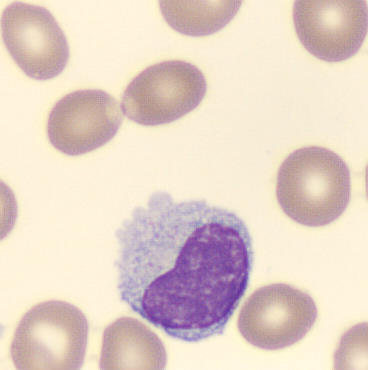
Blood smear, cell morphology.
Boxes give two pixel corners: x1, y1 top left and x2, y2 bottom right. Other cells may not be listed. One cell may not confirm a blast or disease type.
x1=112 y1=193 x2=257 y2=344: large granular lymphocyte